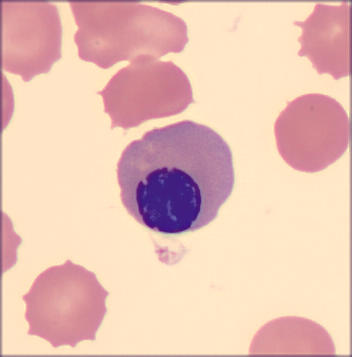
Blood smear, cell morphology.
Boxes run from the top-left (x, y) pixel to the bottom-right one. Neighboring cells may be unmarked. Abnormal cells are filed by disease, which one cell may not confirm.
Erythroblast: (116, 119) to (235, 253)